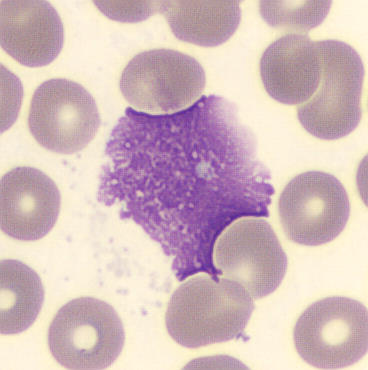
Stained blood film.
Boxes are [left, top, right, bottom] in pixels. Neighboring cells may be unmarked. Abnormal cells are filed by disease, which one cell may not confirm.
Lysed cell: [95, 93, 270, 285]